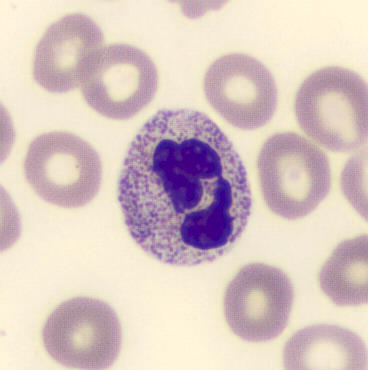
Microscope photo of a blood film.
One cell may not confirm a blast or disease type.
Cell type: neutrophil.